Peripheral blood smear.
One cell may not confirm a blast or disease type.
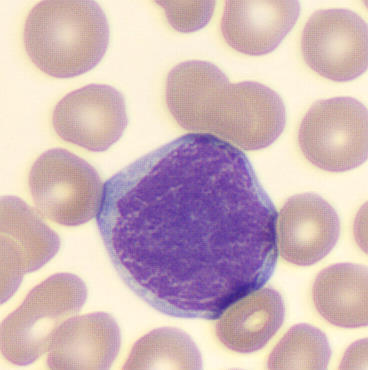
Mantle cell lymphoma cell.